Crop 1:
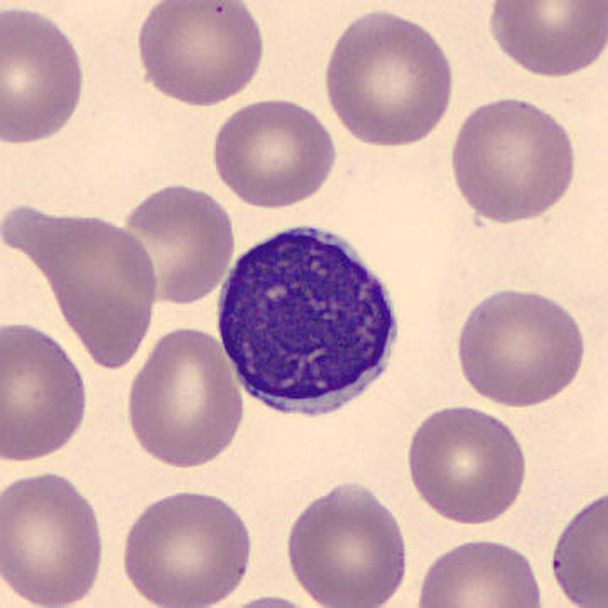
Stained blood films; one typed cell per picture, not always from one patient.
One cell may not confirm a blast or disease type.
Chronic lymphocytic leukemia cell.
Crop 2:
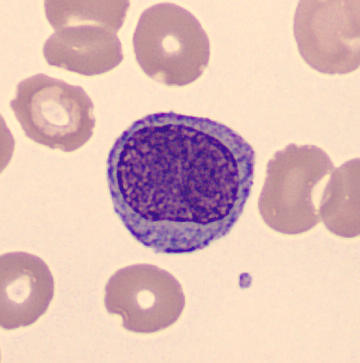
Monoblast.